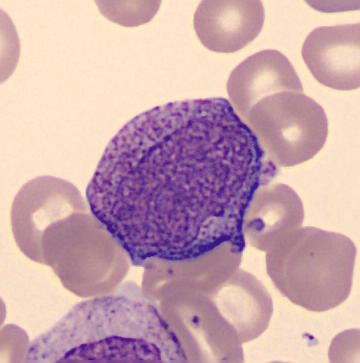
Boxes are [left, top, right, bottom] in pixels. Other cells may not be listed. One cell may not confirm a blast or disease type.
Stained blood film.
Promyelocyte: [85, 96, 263, 295]